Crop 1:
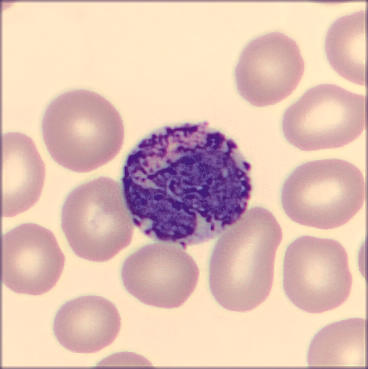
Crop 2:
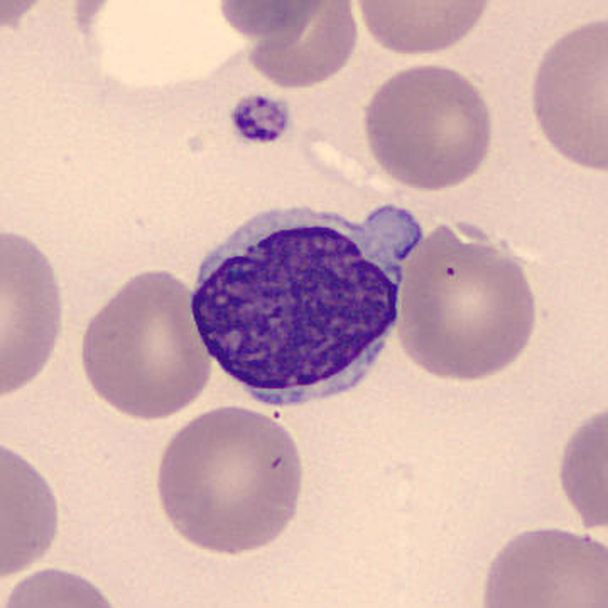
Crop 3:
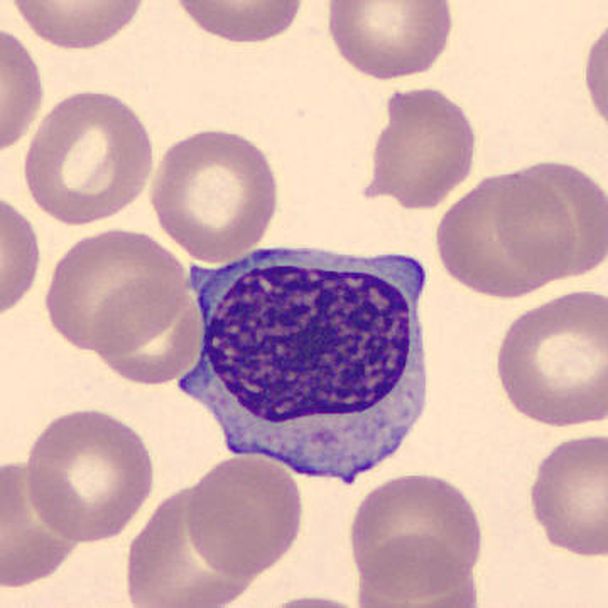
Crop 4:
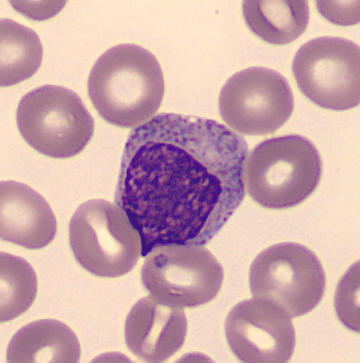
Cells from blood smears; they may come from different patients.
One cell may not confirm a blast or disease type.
Crop 1: basophil
Crop 2: marginal zone lymphoma cell
Crop 3: marginal zone lymphoma cell
Crop 4: myelocyte